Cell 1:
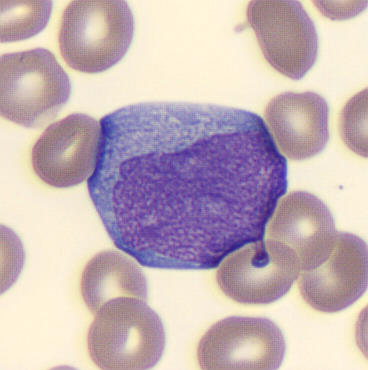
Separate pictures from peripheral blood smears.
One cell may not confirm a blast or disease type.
Monoblast.
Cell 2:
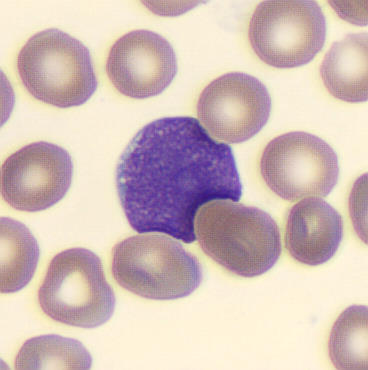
Undifferentiated blast.